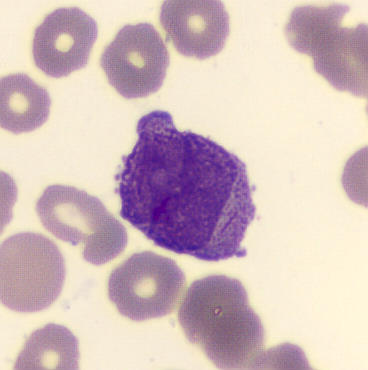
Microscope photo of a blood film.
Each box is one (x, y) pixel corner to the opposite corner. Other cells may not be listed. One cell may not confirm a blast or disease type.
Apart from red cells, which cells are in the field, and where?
Acute promyelocytic leukemia (AML-M3) cell: (114, 112) to (258, 263)